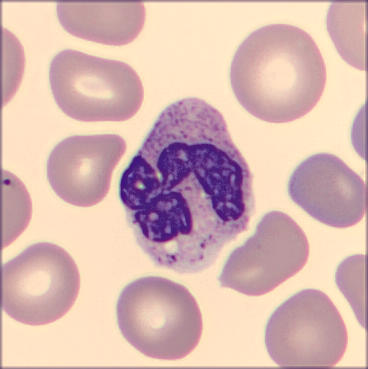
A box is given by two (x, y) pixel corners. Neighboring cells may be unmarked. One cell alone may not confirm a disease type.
Microscope photo of a blood film.
(116, 99)-(257, 275): neutrophil